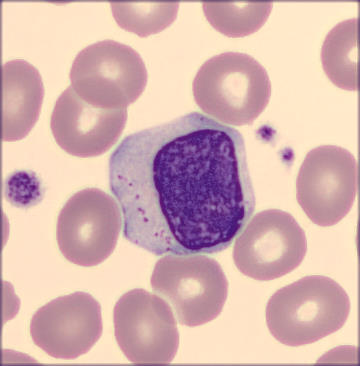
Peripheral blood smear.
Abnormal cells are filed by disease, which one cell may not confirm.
Large granular lymphocyte.